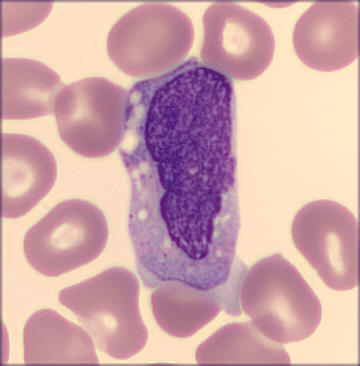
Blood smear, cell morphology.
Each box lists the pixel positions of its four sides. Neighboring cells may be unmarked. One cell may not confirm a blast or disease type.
left=119, top=54, right=242, bottom=292: monocyte